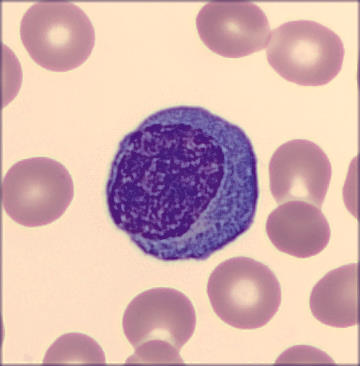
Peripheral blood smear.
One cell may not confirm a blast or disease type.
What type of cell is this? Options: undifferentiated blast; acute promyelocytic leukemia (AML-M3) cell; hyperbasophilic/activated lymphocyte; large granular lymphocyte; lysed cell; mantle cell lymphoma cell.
Hyperbasophilic/activated lymphocyte.